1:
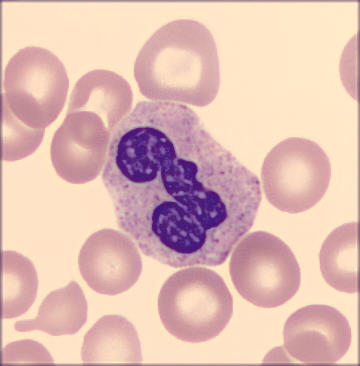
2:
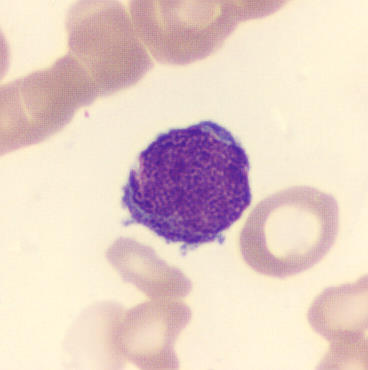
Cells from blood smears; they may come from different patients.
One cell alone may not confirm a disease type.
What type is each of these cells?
1: neutrophil
2: acute promyelocytic leukemia (AML-M3) cell